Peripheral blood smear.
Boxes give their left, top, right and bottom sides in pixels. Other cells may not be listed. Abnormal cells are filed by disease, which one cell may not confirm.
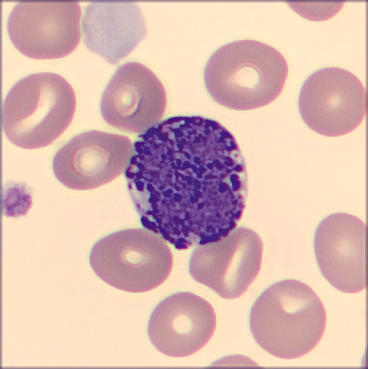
Basophil: left=124, top=112, right=248, bottom=250